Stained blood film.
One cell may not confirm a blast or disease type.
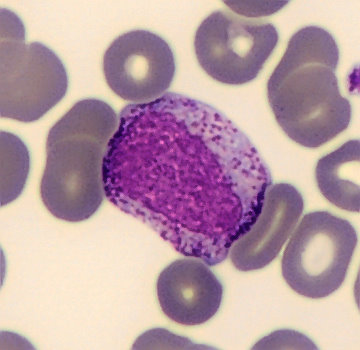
The cell is a myelocyte.